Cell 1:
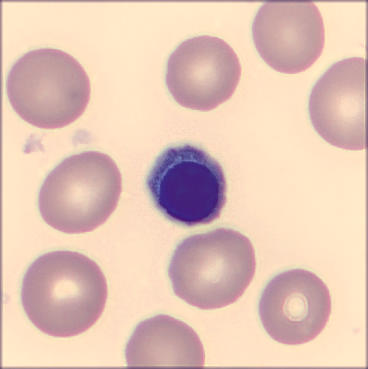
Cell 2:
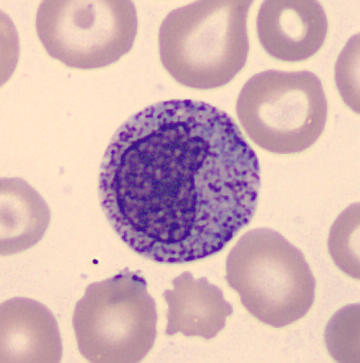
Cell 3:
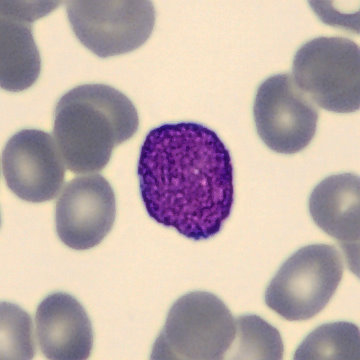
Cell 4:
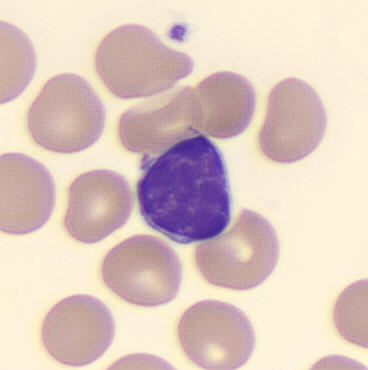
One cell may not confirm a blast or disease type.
Cells from blood smears; they may come from different patients.
Cell 1: erythroblast
Cell 2: promyelocyte
Cell 3: undifferentiated blast
Cell 4: chronic lymphocytic leukemia cell